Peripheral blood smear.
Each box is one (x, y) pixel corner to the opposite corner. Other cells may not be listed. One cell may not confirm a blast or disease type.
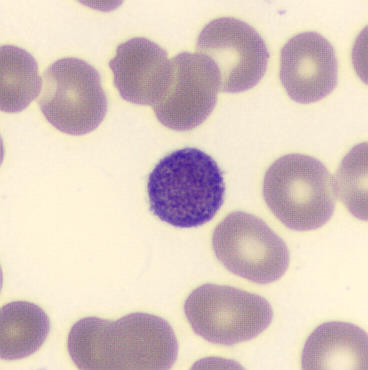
(143, 144) to (228, 229): giant platelet